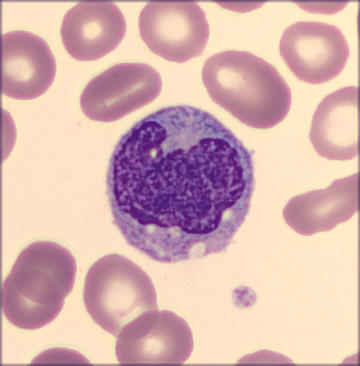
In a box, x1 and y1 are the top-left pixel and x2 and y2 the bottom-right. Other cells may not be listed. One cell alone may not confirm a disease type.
Blood smear, cell morphology.
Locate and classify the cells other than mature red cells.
Monocyte: x1=103 y1=104 x2=256 y2=264